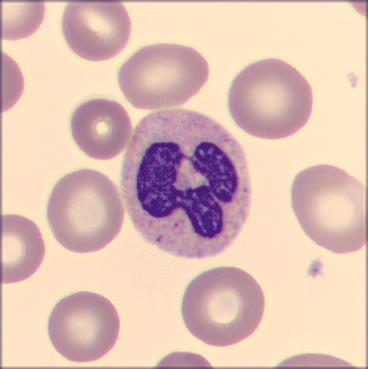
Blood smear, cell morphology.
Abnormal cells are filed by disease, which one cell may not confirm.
Classified as a neutrophil.